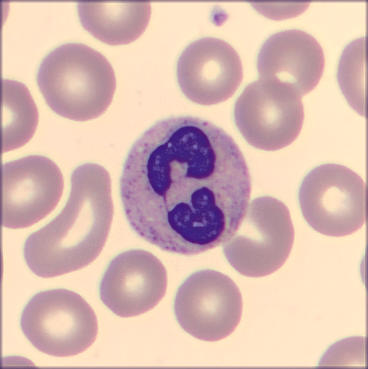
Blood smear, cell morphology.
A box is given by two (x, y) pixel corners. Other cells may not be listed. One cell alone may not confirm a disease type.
Neutrophil: (117, 114)-(253, 257)